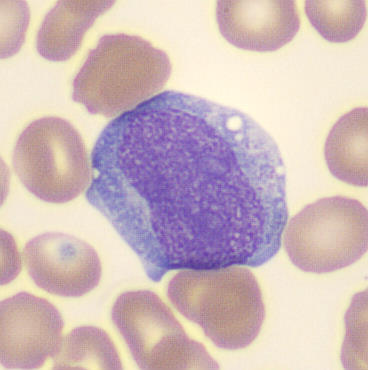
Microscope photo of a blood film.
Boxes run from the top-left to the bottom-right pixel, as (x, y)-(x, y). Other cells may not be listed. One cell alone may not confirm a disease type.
Monoblast: (84, 87)-(291, 278)